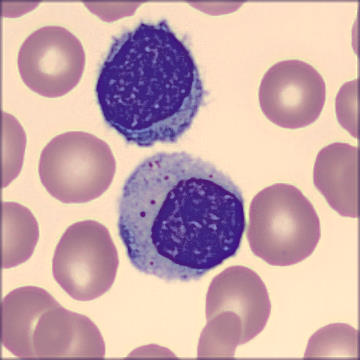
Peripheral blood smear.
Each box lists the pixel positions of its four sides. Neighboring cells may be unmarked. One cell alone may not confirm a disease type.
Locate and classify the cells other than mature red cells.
Large granular lymphocyte: left=94, top=19, right=206, bottom=148
Large granular lymphocyte: left=115, top=150, right=247, bottom=285